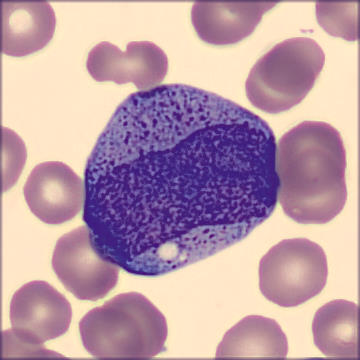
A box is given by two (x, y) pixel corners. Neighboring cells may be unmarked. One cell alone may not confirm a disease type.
Stained blood film.
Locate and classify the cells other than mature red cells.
Acute promyelocytic leukemia (AML-M3) cell: (81, 79)-(281, 277)